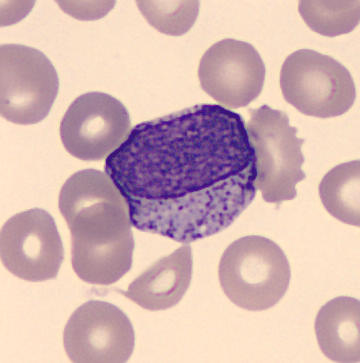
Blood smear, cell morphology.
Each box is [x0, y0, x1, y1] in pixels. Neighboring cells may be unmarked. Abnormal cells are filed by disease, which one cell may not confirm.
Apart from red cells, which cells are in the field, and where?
Myelocyte: [103, 100, 261, 244]